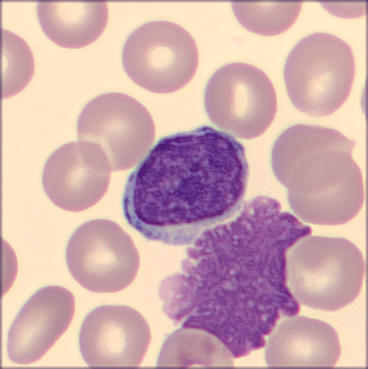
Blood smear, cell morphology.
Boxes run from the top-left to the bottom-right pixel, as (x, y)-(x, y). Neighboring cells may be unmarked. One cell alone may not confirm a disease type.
Chronic lymphocytic leukemia cell: (121, 123)-(251, 245)
Lysed cell: (153, 201)-(264, 356)